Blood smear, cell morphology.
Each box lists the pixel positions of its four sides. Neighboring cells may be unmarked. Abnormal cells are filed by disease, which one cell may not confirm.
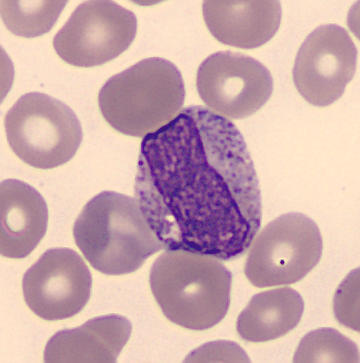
left=133, top=103, right=261, bottom=261: myelocyte